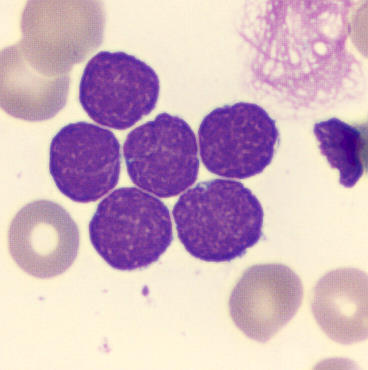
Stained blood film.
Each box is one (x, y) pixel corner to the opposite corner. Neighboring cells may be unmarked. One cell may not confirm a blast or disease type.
Follicular lymphoma cell: (47, 120) to (121, 200)
Follicular lymphoma cell: (75, 49) to (162, 129)
Follicular lymphoma cell: (78, 190) to (168, 265)
Follicular lymphoma cell: (124, 111) to (198, 197)
Follicular lymphoma cell: (172, 176) to (265, 262)
Follicular lymphoma cell: (197, 99) to (280, 180)
6 cells are marked: follicular lymphoma cell (6).